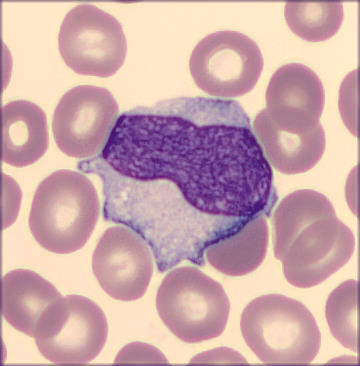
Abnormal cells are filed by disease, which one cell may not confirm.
Peripheral blood smear.
Cell type: hyperbasophilic/activated lymphocyte.